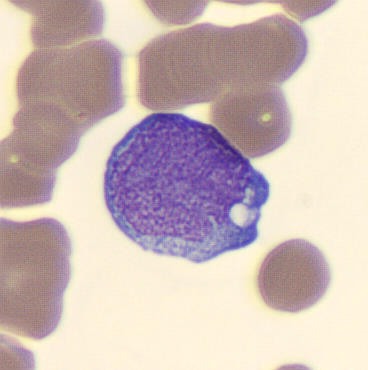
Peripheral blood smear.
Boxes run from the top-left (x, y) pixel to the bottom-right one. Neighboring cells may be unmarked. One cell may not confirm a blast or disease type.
(98, 109) to (275, 268): undifferentiated blast